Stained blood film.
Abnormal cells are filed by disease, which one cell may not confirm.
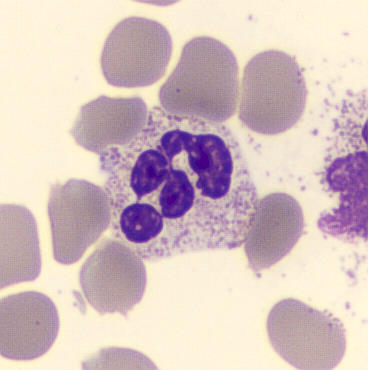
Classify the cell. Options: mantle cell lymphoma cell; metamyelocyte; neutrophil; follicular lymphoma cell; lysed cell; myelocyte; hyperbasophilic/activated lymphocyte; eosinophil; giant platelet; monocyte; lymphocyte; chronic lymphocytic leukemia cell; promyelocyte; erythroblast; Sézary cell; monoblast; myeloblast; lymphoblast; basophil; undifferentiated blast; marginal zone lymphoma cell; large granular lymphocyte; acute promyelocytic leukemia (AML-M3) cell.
Neutrophil.